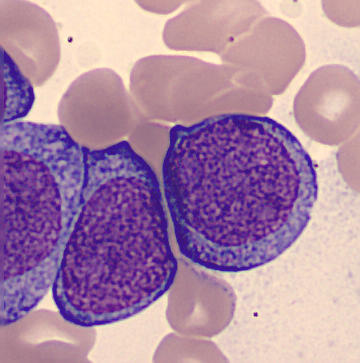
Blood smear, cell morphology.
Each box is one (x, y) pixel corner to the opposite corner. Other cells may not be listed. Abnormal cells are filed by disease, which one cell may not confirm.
Monoblast: (48, 124) to (211, 327)
Monoblast: (166, 106) to (327, 267)